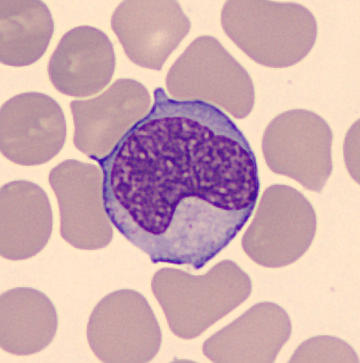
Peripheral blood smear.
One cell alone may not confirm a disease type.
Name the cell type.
Hyperbasophilic/activated lymphocyte.